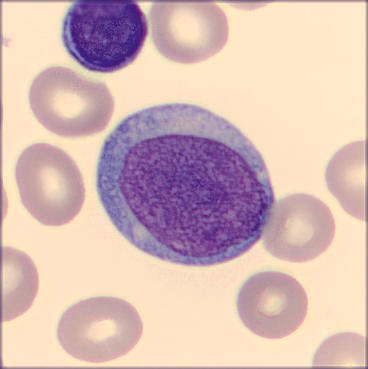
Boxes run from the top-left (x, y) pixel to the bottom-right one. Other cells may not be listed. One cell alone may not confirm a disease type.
Blood smear, cell morphology.
Lymphocyte: (64, 3) to (154, 71)
Monoblast: (92, 100) to (276, 269)